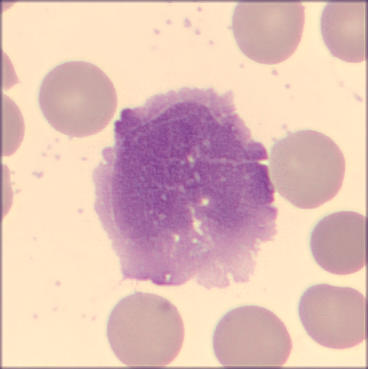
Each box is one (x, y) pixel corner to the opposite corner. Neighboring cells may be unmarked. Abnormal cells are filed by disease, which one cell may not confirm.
Blood smear, cell morphology.
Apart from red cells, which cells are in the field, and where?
Lysed cell: (95, 83) to (277, 292)